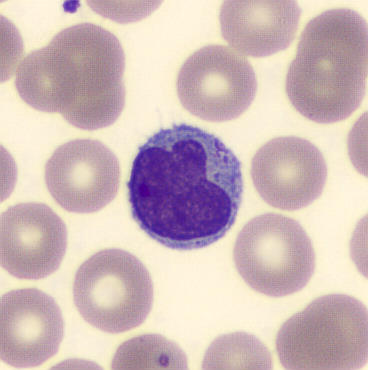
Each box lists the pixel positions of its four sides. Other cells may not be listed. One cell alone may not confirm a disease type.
Microscope photo of a blood film.
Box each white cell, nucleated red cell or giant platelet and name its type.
Large granular lymphocyte: left=125, top=121, right=246, bottom=251